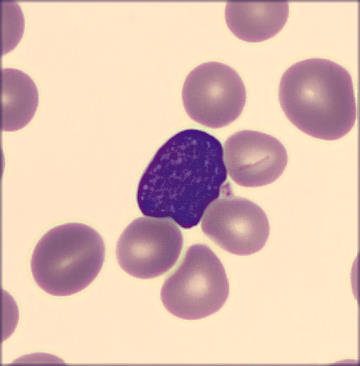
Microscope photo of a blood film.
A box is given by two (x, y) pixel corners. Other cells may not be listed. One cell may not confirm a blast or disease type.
Follicular lymphoma cell: (136, 126)-(227, 228)